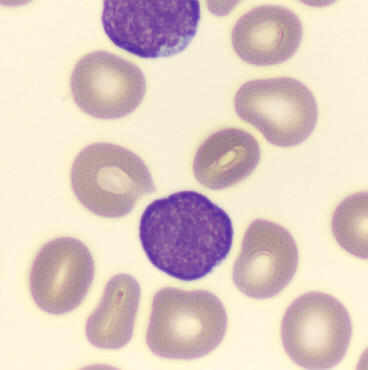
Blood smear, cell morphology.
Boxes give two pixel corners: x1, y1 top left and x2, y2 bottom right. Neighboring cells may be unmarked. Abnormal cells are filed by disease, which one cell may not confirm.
x1=136 y1=187 x2=237 y2=281: follicular lymphoma cell